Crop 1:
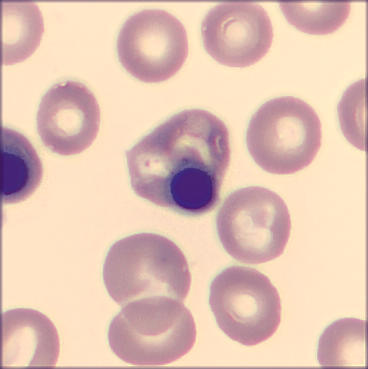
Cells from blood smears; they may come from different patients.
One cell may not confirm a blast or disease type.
Erythroblast.
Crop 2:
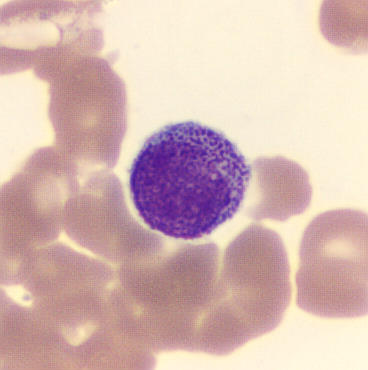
Acute promyelocytic leukemia (AML-M3) cell.